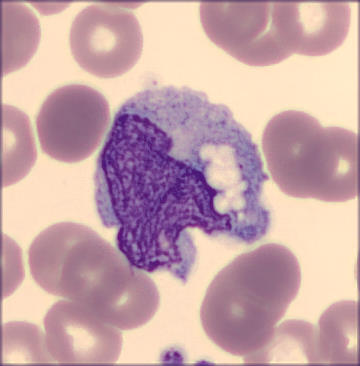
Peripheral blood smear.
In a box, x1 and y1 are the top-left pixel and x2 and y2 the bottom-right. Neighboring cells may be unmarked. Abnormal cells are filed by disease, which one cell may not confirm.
Monocyte: x1=93 y1=82 x2=271 y2=282